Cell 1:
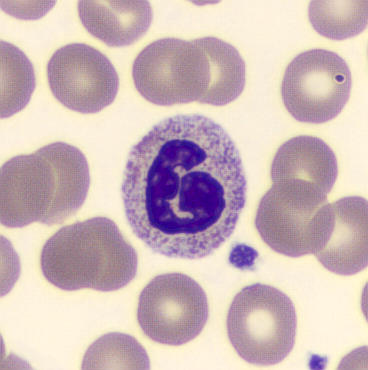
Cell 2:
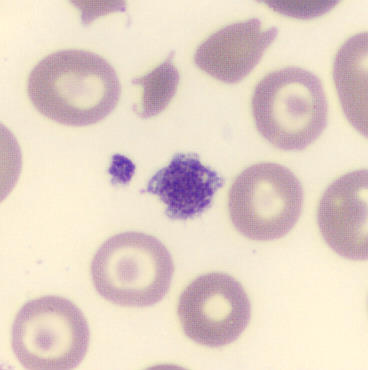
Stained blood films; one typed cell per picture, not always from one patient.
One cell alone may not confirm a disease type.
Cell 1: neutrophil
Cell 2: giant platelet